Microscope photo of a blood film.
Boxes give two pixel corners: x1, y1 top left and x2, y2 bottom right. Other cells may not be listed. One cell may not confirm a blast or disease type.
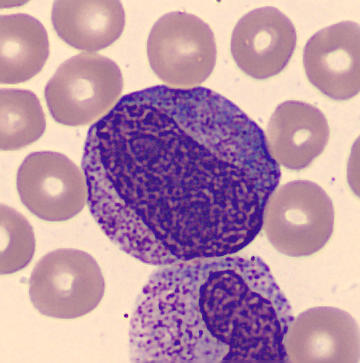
Promyelocyte: x1=79 y1=81 x2=280 y2=268